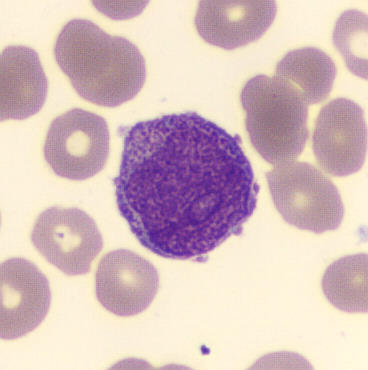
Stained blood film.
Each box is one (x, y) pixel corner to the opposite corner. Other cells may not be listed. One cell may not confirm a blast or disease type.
Acute promyelocytic leukemia (AML-M3) cell: (112, 109) to (259, 263)